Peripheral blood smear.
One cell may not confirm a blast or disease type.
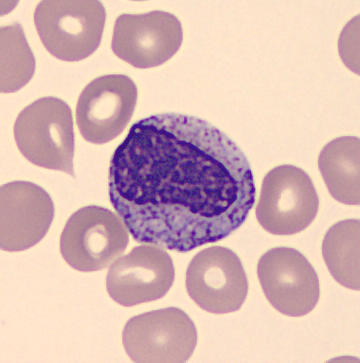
Classified as a metamyelocyte.